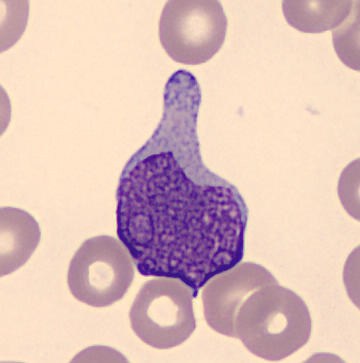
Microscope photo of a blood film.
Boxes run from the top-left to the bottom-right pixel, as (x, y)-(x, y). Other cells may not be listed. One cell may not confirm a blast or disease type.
Myeloblast: (111, 48)-(250, 249)